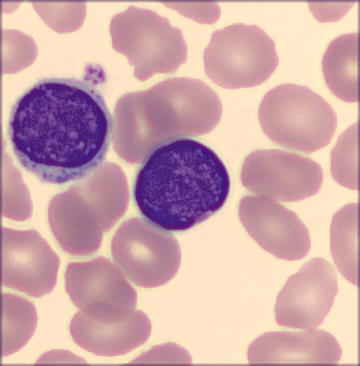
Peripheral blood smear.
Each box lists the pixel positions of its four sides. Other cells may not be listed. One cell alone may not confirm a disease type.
left=7, top=77, right=110, bottom=184: lymphoblast
left=132, top=136, right=230, bottom=232: lymphoblast